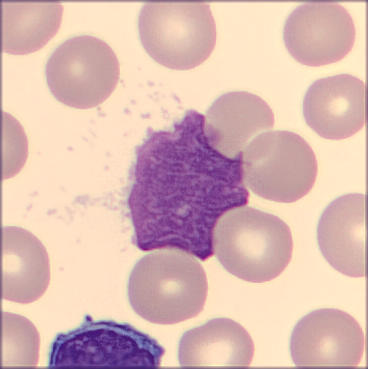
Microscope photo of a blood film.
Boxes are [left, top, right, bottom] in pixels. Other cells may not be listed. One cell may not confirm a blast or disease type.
Lysed cell: [125, 112, 248, 262]